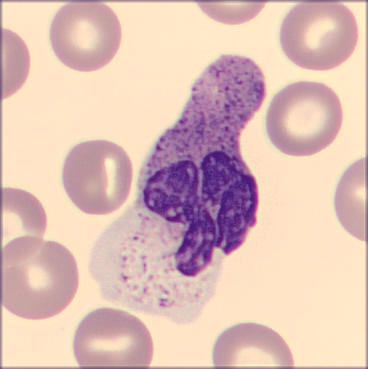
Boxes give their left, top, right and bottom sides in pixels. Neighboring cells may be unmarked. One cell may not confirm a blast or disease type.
Microscope photo of a blood film.
left=132, top=73, right=259, bottom=315: neutrophil